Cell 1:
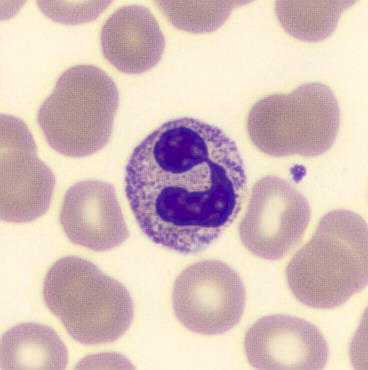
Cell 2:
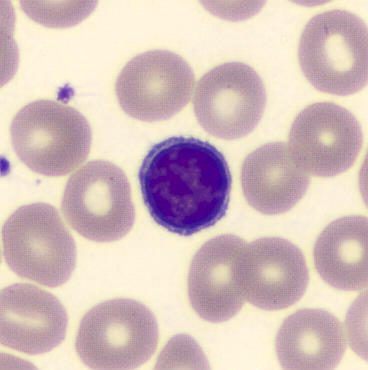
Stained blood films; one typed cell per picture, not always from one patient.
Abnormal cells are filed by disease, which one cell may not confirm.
Cell 1: neutrophil
Cell 2: lymphocyte